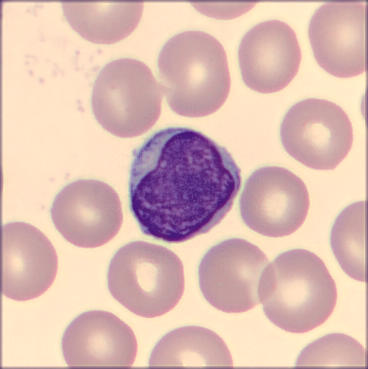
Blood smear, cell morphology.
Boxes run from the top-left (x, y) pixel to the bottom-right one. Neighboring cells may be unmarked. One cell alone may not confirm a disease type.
(127, 125) to (241, 244): chronic lymphocytic leukemia cell